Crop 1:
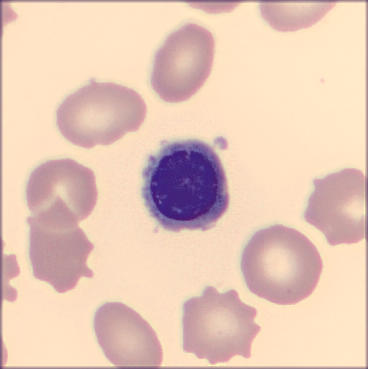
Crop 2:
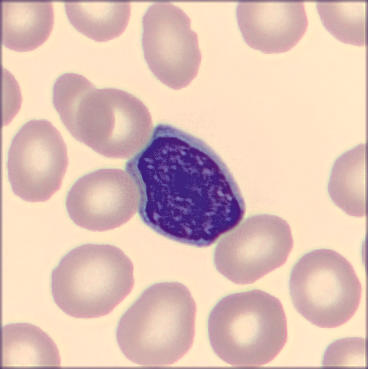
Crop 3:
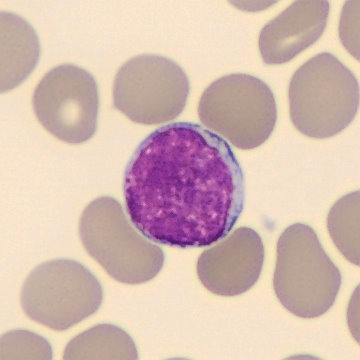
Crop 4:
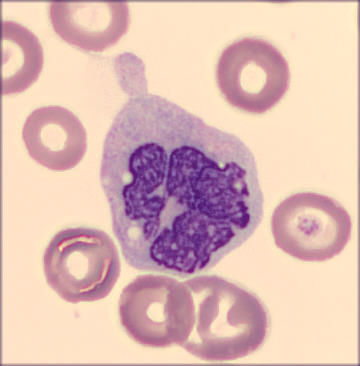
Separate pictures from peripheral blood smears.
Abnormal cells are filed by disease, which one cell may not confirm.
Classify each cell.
Crop 1: erythroblast
Crop 2: chronic lymphocytic leukemia cell
Crop 3: chronic lymphocytic leukemia cell
Crop 4: monocyte